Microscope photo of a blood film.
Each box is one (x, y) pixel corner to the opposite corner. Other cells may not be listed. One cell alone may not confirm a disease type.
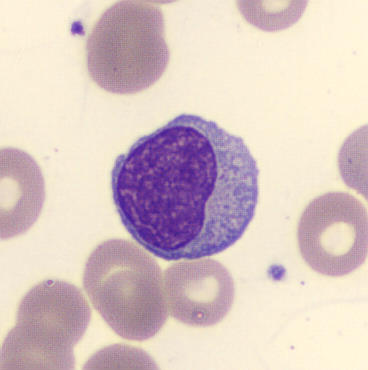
Hyperbasophilic/activated lymphocyte: (108, 111) to (262, 262)